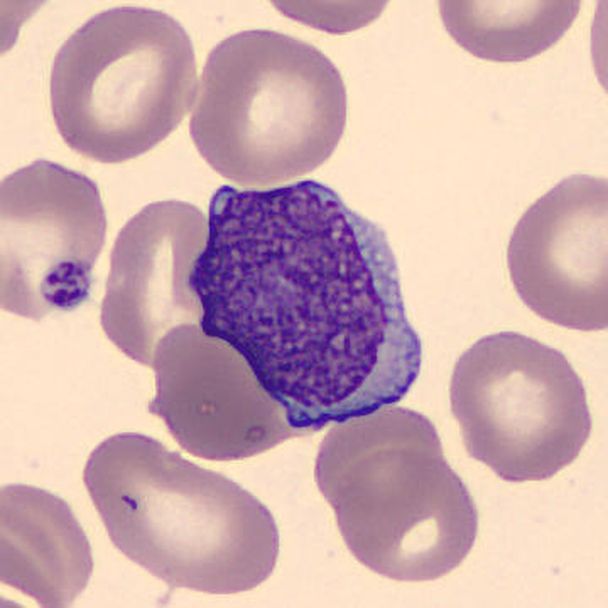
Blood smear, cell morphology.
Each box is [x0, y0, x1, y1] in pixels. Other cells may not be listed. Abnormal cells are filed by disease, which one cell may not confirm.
Myeloblast: [181, 172, 421, 437]